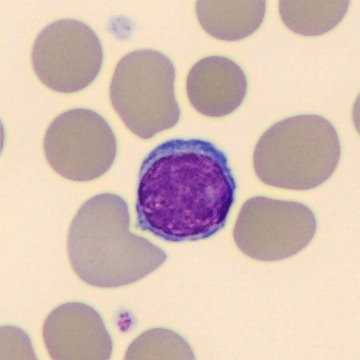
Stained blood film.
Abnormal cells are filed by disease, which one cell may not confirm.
The cell is a lymphocyte.